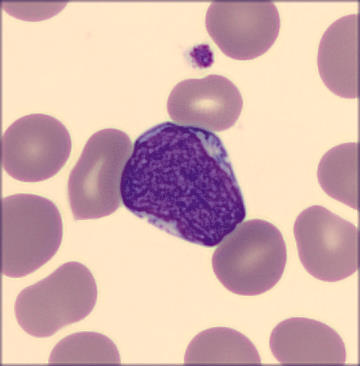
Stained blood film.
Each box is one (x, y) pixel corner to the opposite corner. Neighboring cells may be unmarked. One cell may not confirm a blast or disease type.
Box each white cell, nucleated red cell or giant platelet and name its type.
Follicular lymphoma cell: (118, 120) to (247, 248)